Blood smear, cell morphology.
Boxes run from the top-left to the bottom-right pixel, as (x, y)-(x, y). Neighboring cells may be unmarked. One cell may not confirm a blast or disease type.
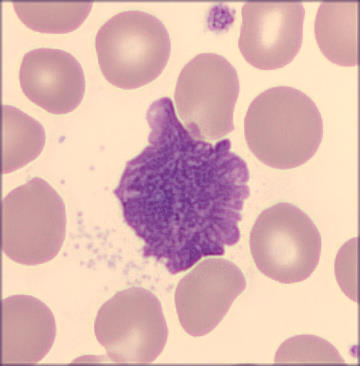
(113, 103)-(252, 273): lysed cell